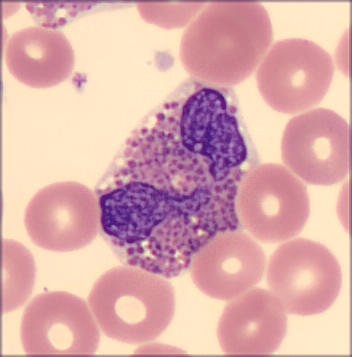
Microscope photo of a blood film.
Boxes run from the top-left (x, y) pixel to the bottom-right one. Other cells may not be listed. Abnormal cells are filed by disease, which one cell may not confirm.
(15, 1) to (165, 27): eosinophil
(92, 77) to (250, 281): eosinophil